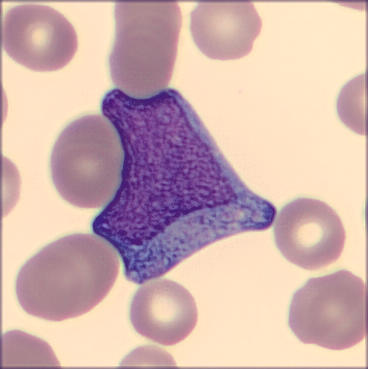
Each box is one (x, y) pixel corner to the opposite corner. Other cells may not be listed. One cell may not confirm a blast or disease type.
Peripheral blood smear.
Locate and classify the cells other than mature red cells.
Myeloblast: (89, 79) to (272, 286)